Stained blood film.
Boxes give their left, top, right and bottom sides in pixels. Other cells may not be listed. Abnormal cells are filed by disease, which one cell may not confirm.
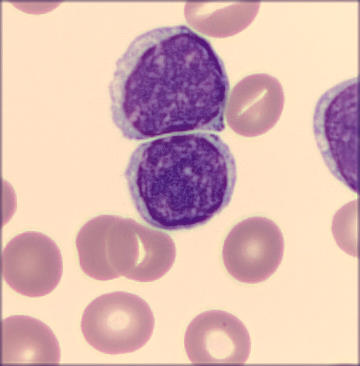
left=109, top=23, right=227, bottom=142: chronic lymphocytic leukemia cell
left=124, top=131, right=238, bottom=230: chronic lymphocytic leukemia cell